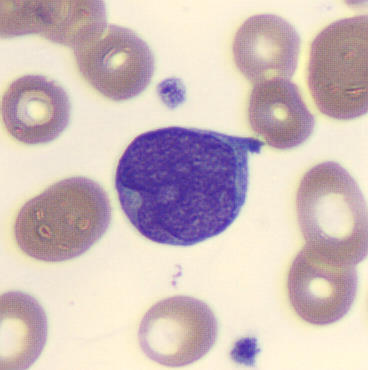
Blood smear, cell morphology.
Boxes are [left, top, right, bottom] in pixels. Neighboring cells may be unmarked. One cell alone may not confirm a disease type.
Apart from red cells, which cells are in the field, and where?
Myeloblast: [109, 122, 264, 251]